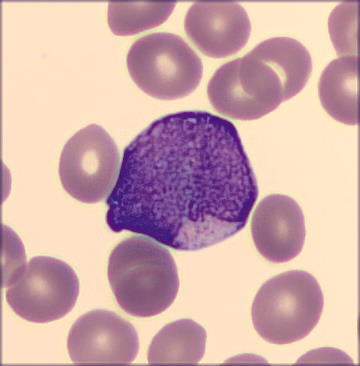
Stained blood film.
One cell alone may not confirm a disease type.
Cell type: myeloblast.